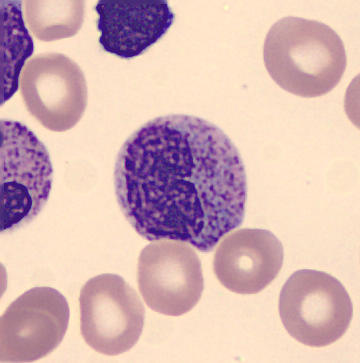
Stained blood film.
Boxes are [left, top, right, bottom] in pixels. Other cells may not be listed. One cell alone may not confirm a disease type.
Metamyelocyte: [110, 112, 249, 255]